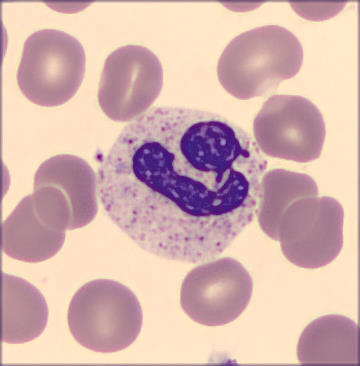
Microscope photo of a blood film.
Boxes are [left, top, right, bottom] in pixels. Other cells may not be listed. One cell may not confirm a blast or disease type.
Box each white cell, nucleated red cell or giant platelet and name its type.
Neutrophil: [97, 105, 259, 266]